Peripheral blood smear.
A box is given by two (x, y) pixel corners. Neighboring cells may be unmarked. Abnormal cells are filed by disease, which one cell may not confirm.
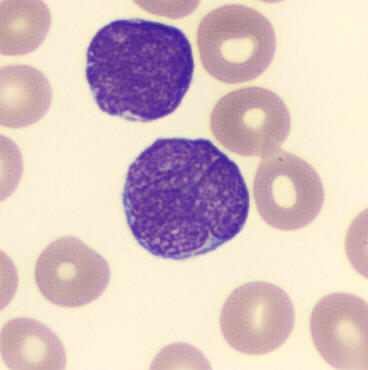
(83, 14)-(196, 125): mantle cell lymphoma cell
(120, 134)-(250, 261): mantle cell lymphoma cell